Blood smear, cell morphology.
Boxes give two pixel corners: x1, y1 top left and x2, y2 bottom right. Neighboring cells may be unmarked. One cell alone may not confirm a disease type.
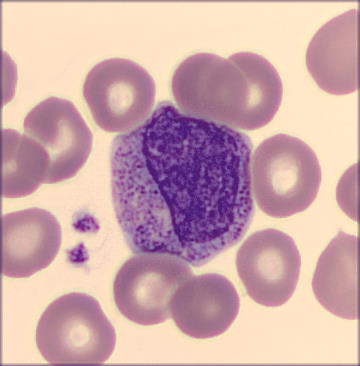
Myelocyte: x1=108 y1=103 x2=255 y2=267